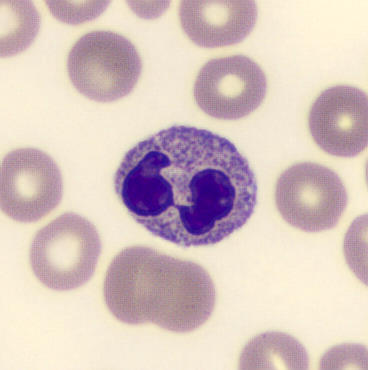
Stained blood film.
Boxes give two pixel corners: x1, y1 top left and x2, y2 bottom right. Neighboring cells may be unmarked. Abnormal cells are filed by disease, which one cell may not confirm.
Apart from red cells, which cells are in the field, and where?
Neutrophil: x1=114 y1=121 x2=260 y2=251